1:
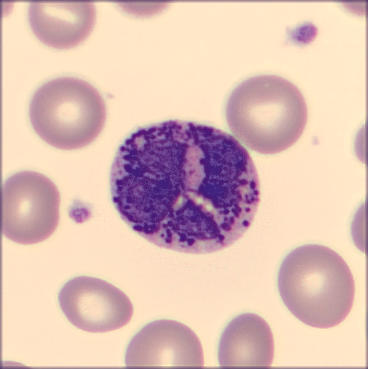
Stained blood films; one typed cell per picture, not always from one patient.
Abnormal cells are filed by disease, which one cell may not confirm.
Basophil.
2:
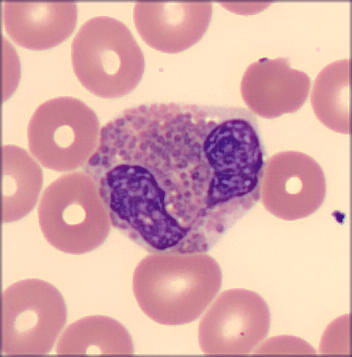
Eosinophil.
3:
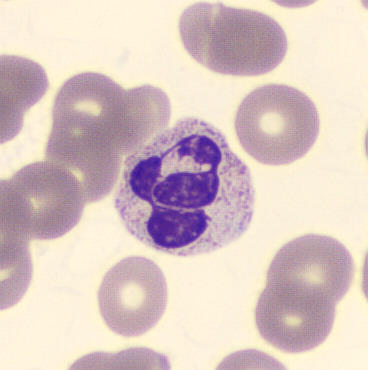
Neutrophil.
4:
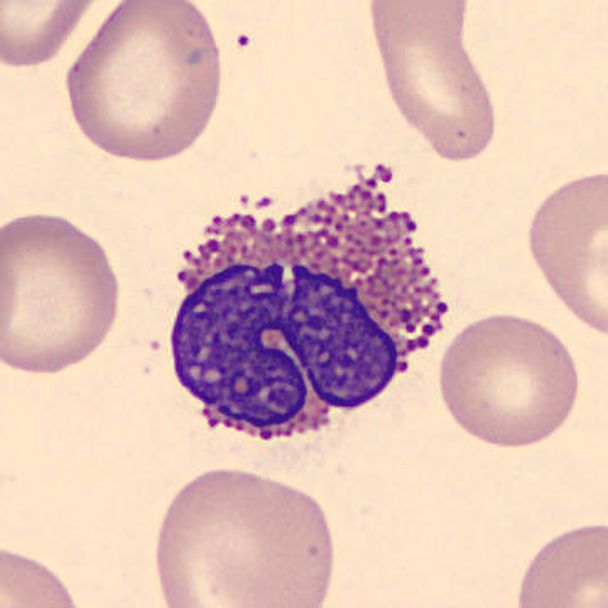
Eosinophil.
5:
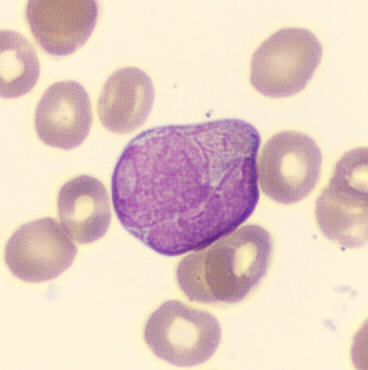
Acute promyelocytic leukemia (AML-M3) cell.
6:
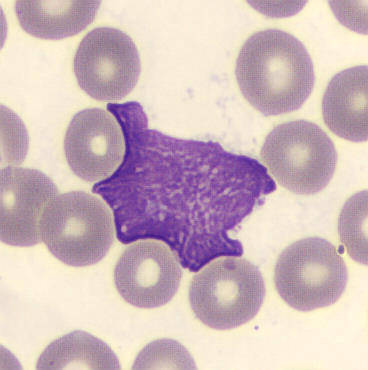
Lysed cell.
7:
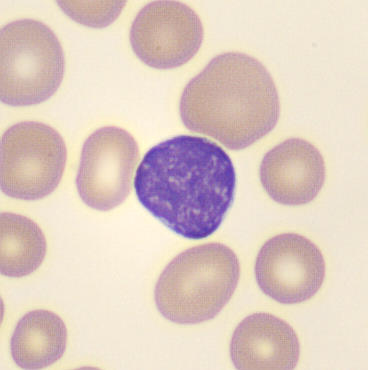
Lymphocyte.
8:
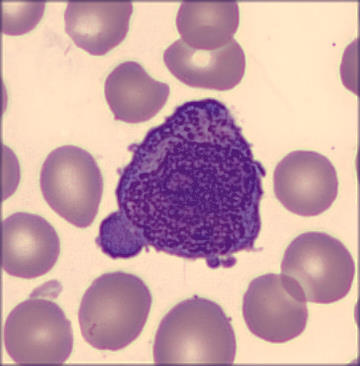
Acute promyelocytic leukemia (AML-M3) cell.